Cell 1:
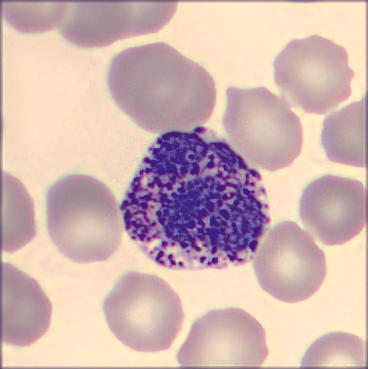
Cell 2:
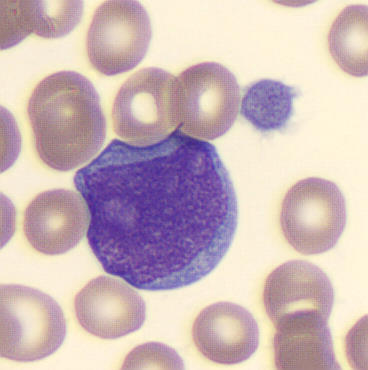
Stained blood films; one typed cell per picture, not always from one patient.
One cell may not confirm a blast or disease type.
Cell 1: basophil
Cell 2: myeloblast